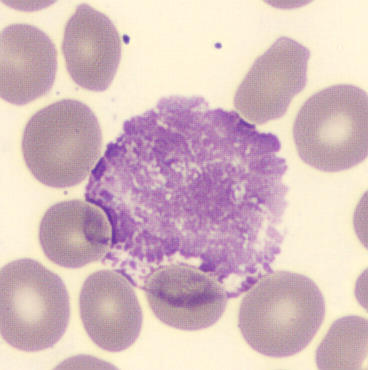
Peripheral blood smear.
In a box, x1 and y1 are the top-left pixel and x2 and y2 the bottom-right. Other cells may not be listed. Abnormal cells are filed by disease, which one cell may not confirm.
Lysed cell: x1=83 y1=88 x2=287 y2=322